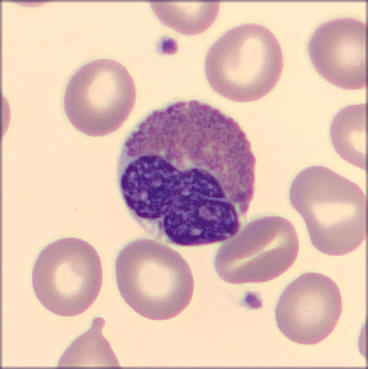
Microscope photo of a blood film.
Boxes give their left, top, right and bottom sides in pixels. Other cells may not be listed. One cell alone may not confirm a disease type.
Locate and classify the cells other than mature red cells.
Eosinophil: left=115, top=98, right=257, bottom=250